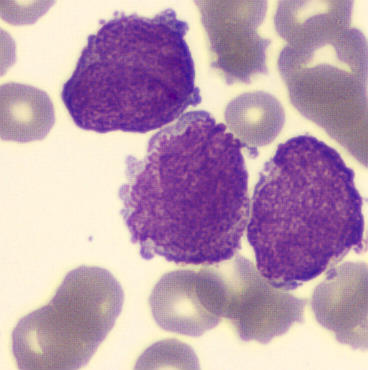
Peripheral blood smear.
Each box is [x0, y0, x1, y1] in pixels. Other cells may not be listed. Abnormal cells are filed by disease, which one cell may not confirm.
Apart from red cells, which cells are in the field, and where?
3 cells are marked: acute promyelocytic leukemia (AML-M3) cell (3).
Acute promyelocytic leukemia (AML-M3) cell: [61, 8, 200, 137]
Acute promyelocytic leukemia (AML-M3) cell: [117, 109, 253, 267]
Acute promyelocytic leukemia (AML-M3) cell: [245, 133, 366, 290]